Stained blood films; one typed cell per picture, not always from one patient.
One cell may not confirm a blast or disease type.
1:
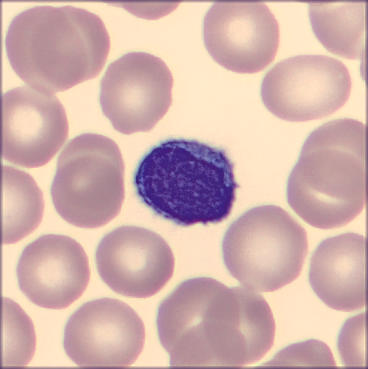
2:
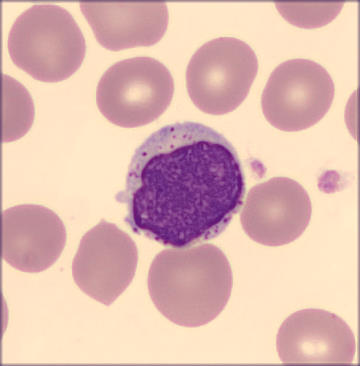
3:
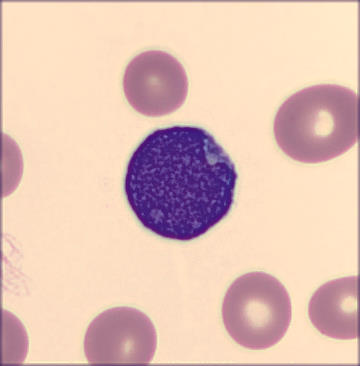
1: lymphocyte
2: large granular lymphocyte
3: lymphoblast